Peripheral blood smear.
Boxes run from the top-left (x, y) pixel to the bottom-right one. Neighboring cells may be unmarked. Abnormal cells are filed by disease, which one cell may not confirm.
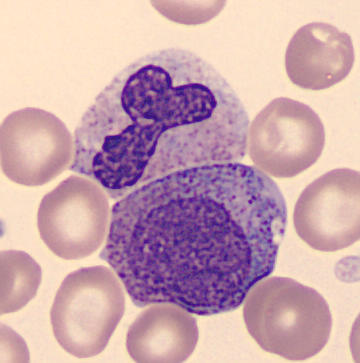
Promyelocyte: (101, 162) to (287, 317)